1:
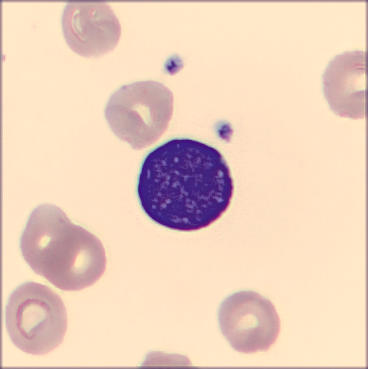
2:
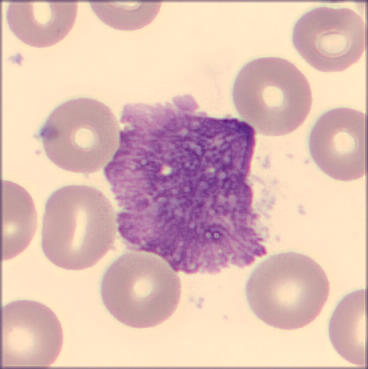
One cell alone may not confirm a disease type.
Cells from blood smears; they may come from different patients.
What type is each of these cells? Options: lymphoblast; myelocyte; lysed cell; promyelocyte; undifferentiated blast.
1: lymphoblast
2: lysed cell